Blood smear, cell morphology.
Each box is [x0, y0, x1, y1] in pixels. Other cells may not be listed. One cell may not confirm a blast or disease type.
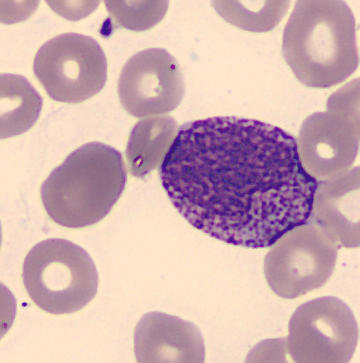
[158, 111, 313, 250]: promyelocyte